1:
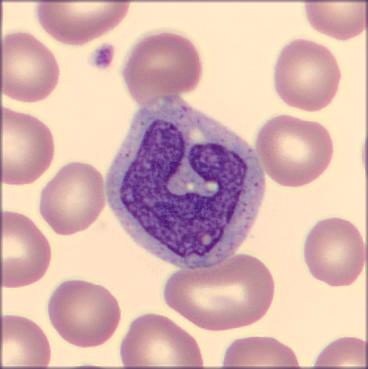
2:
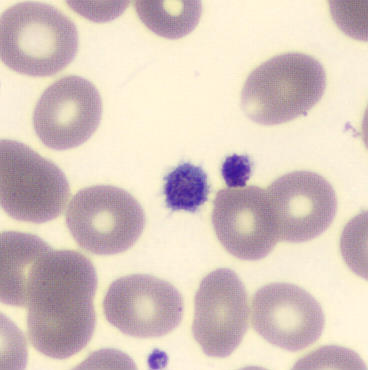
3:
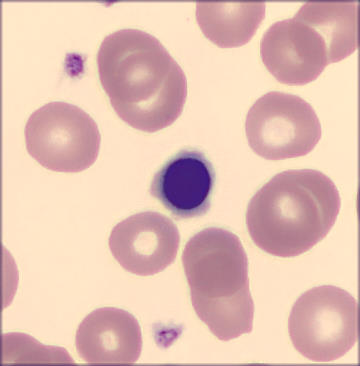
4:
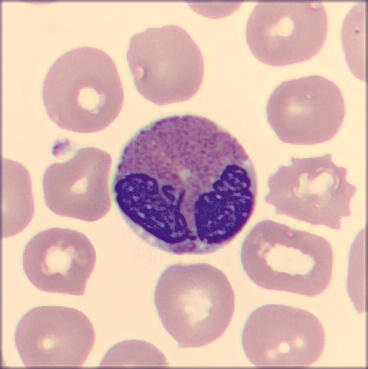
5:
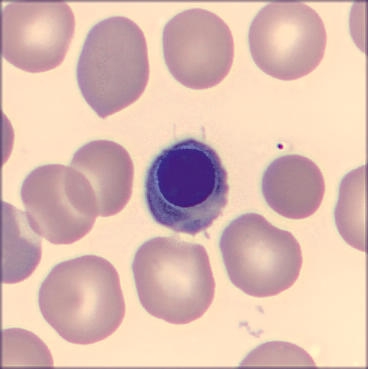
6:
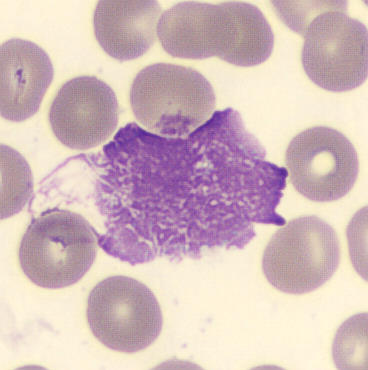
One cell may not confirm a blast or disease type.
Stained blood films; one typed cell per picture, not always from one patient.
1: monocyte
2: giant platelet
3: erythroblast
4: eosinophil
5: erythroblast
6: lysed cell